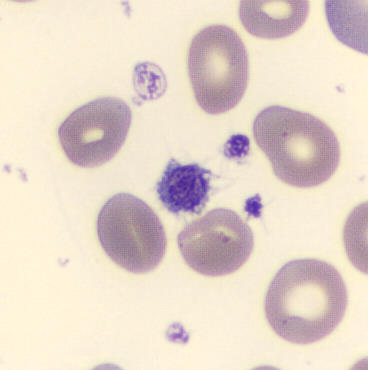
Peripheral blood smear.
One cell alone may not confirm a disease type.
Cell type: giant platelet.